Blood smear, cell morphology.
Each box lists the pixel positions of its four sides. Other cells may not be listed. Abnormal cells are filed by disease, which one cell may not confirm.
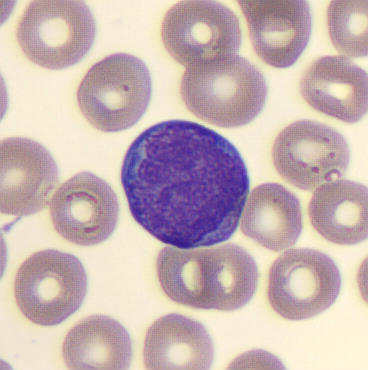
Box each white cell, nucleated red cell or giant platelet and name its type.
Undifferentiated blast: left=116, top=114, right=255, bottom=254